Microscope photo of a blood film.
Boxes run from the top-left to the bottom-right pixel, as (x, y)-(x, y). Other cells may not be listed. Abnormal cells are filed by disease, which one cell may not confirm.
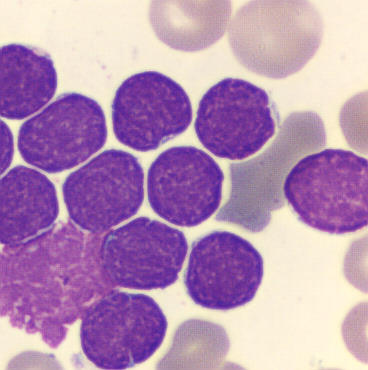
7 cells are marked: follicular lymphoma cell (6) and lysed cell (1).
(0, 41)-(59, 120): follicular lymphoma cell
(5, 198)-(80, 326): lysed cell
(78, 287)-(169, 369): follicular lymphoma cell
(95, 213)-(189, 291): follicular lymphoma cell
(182, 228)-(265, 312): follicular lymphoma cell
(194, 76)-(278, 159): follicular lymphoma cell
(282, 145)-(368, 236): follicular lymphoma cell